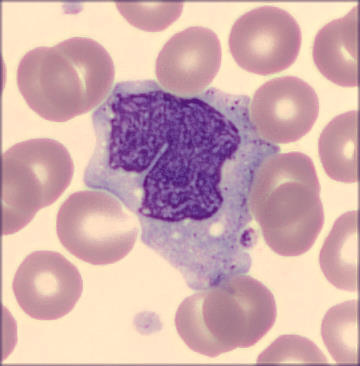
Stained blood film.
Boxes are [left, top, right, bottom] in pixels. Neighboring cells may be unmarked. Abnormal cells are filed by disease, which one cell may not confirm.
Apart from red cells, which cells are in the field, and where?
Monocyte: [84, 76, 266, 293]